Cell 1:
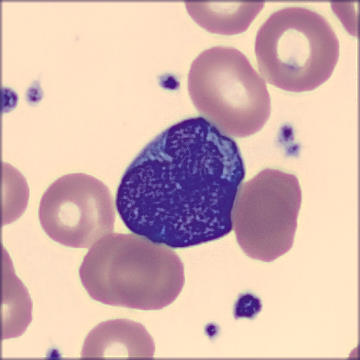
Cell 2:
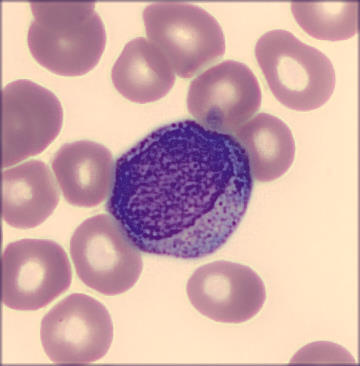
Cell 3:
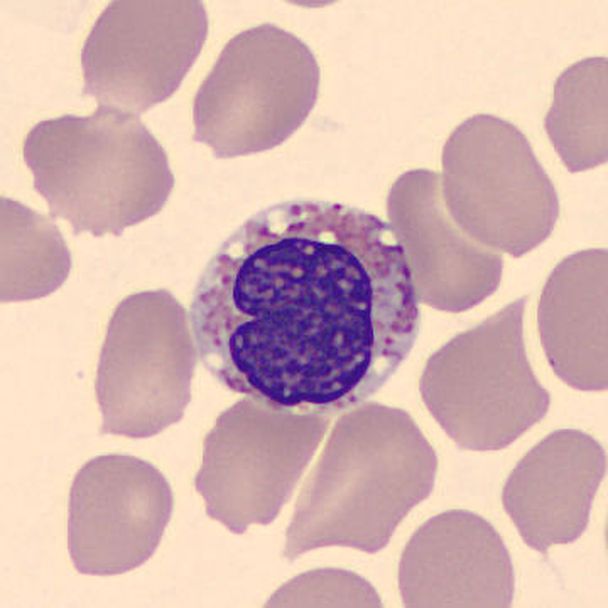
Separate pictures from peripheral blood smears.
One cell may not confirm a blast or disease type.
Cell 1: myeloblast
Cell 2: myelocyte
Cell 3: eosinophil